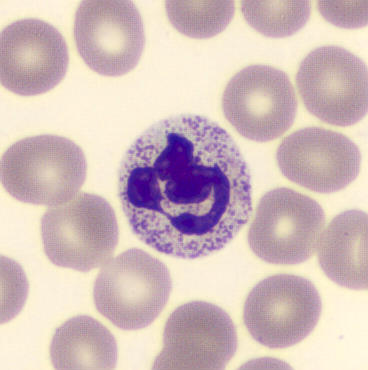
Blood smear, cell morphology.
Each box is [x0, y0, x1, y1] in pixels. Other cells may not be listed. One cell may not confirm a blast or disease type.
[116, 112, 256, 262]: neutrophil